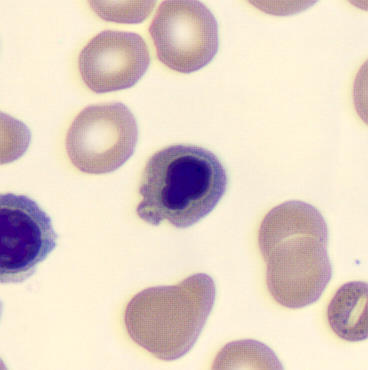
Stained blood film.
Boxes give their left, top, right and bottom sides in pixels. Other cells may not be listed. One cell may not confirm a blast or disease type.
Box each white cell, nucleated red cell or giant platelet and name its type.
Erythroblast: left=0, top=190, right=59, bottom=286
Erythroblast: left=134, top=140, right=231, bottom=229